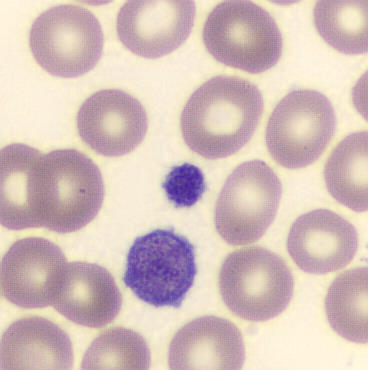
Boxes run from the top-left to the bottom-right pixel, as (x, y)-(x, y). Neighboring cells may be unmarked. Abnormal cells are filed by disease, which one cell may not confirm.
Microscope photo of a blood film.
Giant platelet: (123, 226)-(199, 308)
Giant platelet: (151, 138)-(216, 208)